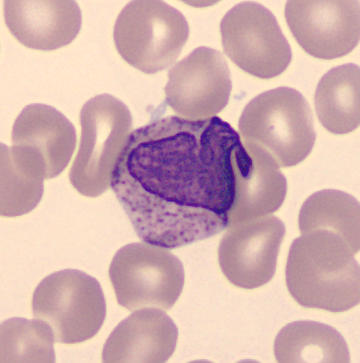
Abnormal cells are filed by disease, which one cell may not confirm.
Peripheral blood smear.
Classified as a metamyelocyte.